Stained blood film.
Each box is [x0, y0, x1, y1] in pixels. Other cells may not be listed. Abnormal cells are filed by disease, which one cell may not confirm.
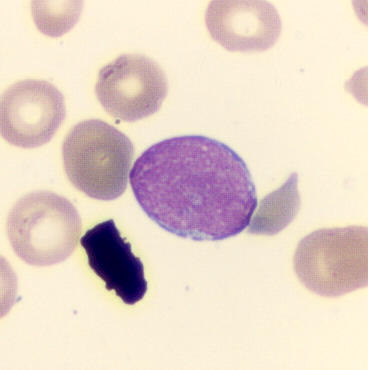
Lymphoblast: [128, 133, 259, 243]